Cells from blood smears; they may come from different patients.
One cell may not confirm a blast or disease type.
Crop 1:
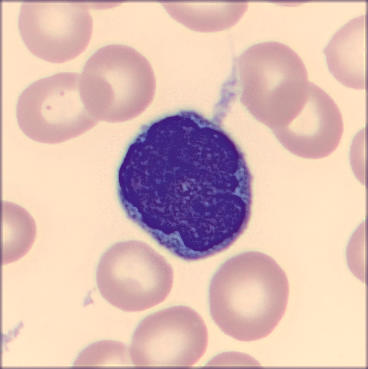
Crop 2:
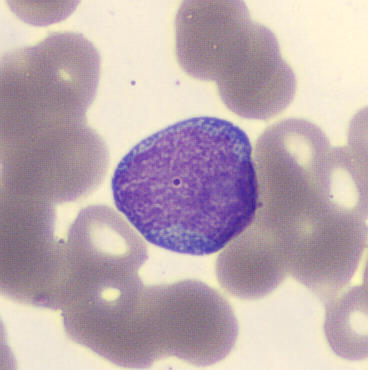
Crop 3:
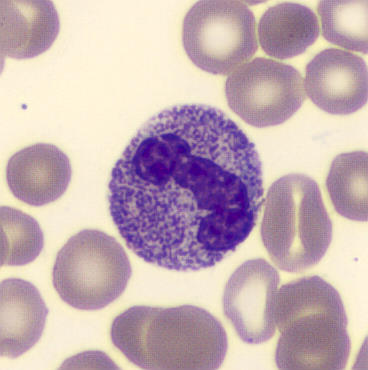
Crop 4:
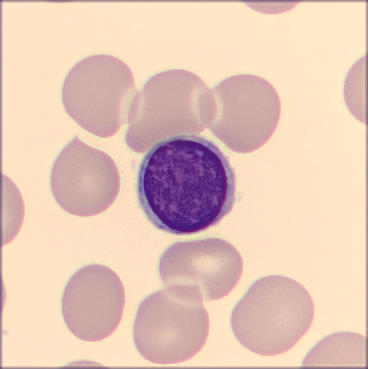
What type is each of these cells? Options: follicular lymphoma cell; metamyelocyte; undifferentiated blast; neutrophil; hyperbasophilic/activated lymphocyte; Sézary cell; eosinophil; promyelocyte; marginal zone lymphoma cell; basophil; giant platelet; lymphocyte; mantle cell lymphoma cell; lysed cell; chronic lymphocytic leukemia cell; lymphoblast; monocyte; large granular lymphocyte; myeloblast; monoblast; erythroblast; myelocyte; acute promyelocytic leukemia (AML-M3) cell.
Crop 1: Sézary cell
Crop 2: monoblast
Crop 3: neutrophil
Crop 4: chronic lymphocytic leukemia cell